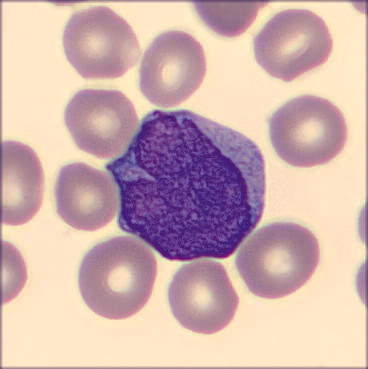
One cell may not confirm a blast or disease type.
Peripheral blood smear.
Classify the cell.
Myeloblast.